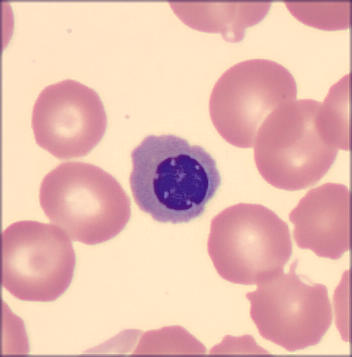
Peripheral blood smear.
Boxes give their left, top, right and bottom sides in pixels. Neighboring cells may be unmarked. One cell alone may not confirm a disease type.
Erythroblast: left=128, top=132, right=221, bottom=225